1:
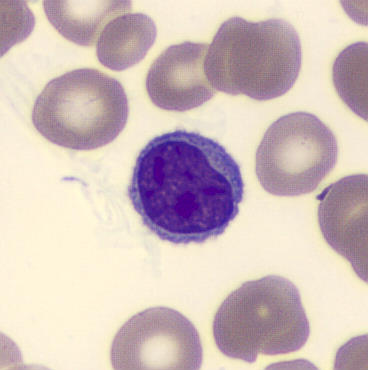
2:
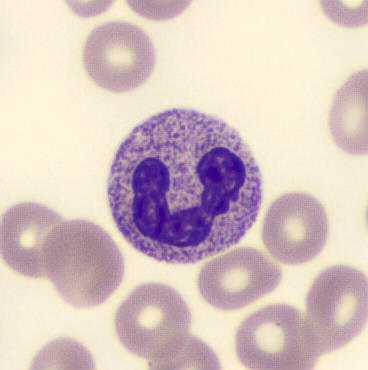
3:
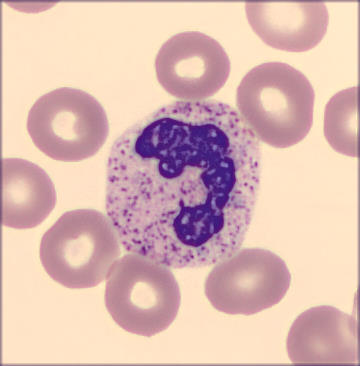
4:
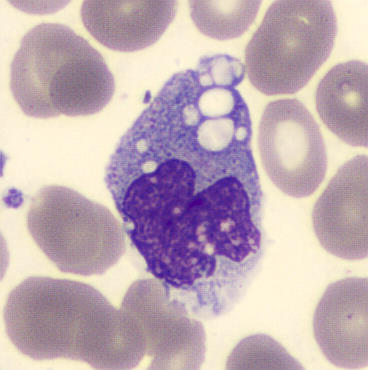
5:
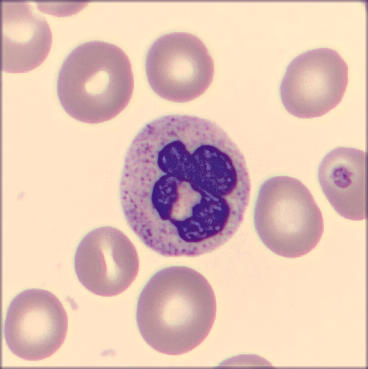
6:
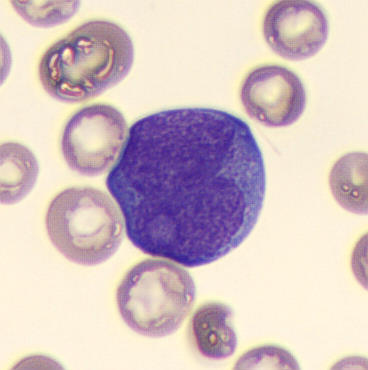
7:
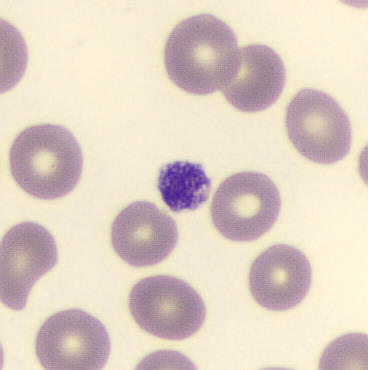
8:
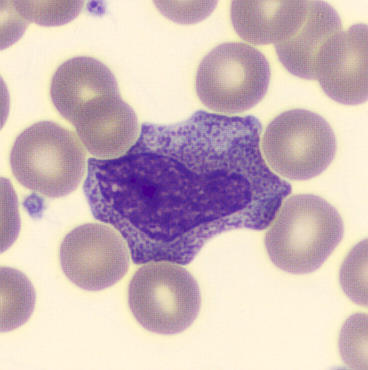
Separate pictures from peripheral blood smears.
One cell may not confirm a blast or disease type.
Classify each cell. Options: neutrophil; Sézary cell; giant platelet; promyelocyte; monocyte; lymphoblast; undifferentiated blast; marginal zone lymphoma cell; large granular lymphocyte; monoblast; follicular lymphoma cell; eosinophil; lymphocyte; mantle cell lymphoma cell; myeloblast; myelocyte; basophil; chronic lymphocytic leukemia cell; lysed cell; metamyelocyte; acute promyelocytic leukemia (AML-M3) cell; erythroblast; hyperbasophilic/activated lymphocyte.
1: lymphocyte
2: neutrophil
3: neutrophil
4: monocyte
5: neutrophil
6: acute promyelocytic leukemia (AML-M3) cell
7: giant platelet
8: promyelocyte